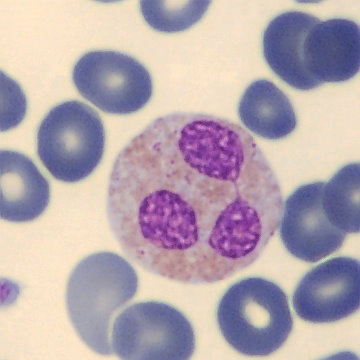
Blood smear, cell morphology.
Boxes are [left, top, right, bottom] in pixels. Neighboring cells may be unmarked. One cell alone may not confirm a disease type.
Eosinophil: [104, 109, 282, 288]